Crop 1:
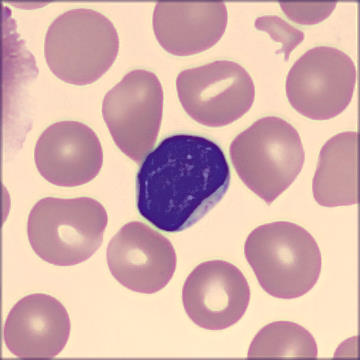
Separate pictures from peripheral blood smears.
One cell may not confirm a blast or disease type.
Chronic lymphocytic leukemia cell.
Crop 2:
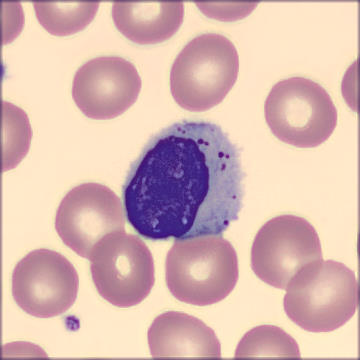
Large granular lymphocyte.
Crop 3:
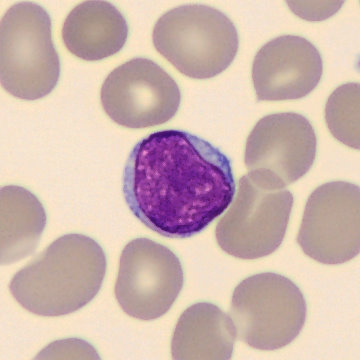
Chronic lymphocytic leukemia cell.
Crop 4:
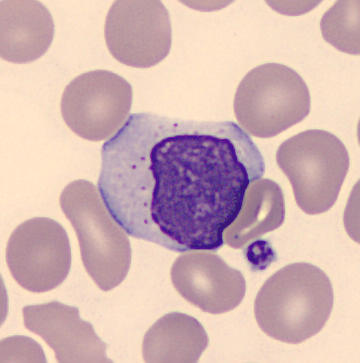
Large granular lymphocyte.
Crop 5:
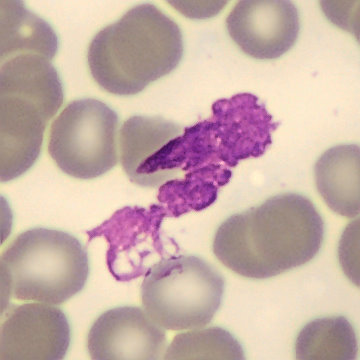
Lysed cell.
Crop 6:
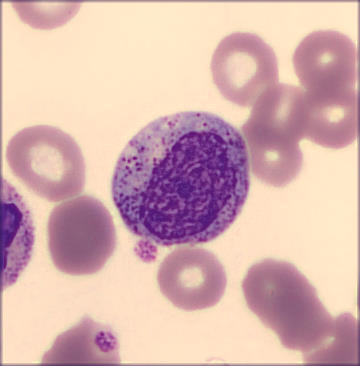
Myelocyte.
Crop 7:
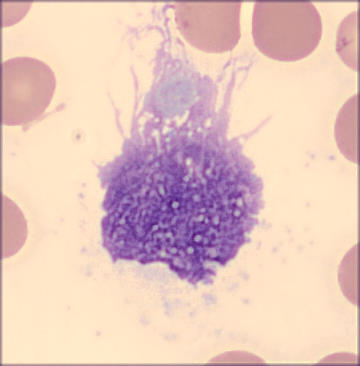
Lysed cell.
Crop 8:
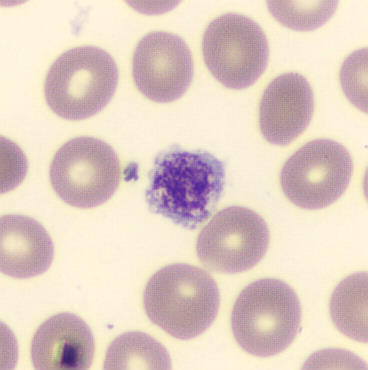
Giant platelet.